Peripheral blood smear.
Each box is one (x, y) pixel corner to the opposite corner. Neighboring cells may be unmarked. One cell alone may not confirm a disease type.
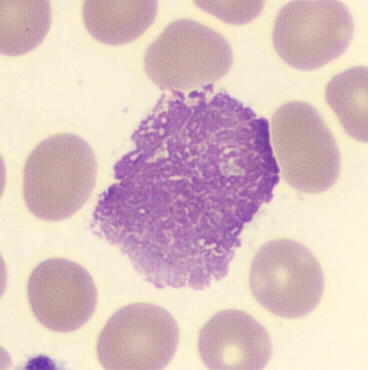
Lysed cell: (87, 85) to (277, 294)